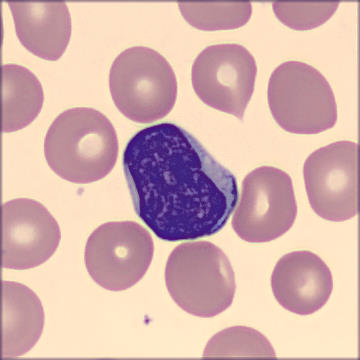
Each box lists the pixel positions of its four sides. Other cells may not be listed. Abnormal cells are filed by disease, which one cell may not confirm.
Peripheral blood smear.
Chronic lymphocytic leukemia cell: left=122, top=121, right=237, bottom=242